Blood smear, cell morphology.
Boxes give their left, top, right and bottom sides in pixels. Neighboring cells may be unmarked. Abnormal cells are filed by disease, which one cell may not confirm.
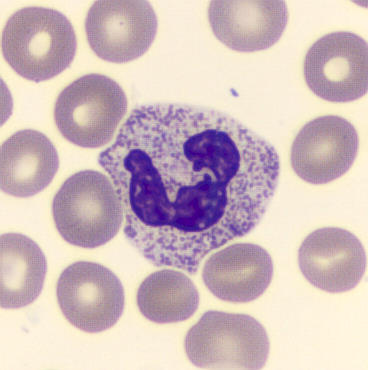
left=96, top=97, right=282, bottom=277: neutrophil